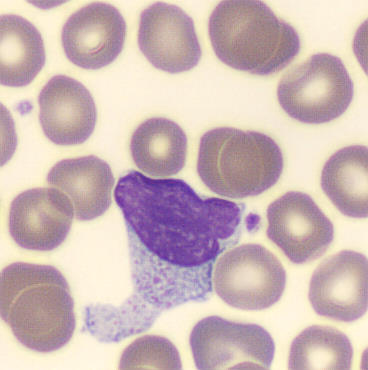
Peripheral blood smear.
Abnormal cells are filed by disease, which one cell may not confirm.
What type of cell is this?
The cell is a large granular lymphocyte.